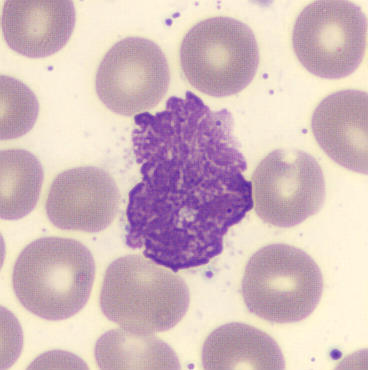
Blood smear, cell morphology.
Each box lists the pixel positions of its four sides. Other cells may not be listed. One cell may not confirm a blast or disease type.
Lysed cell: left=121, top=89, right=254, bottom=275